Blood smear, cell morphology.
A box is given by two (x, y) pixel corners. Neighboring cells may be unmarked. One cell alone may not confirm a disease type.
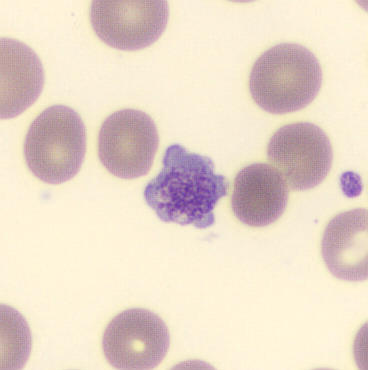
Giant platelet: (140, 142)-(228, 231)